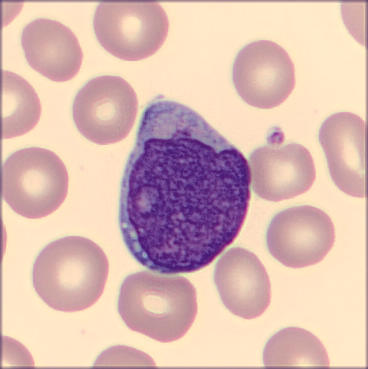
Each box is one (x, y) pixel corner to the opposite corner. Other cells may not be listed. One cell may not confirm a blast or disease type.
Blood smear, cell morphology.
Lymphoblast: (114, 101) to (254, 274)